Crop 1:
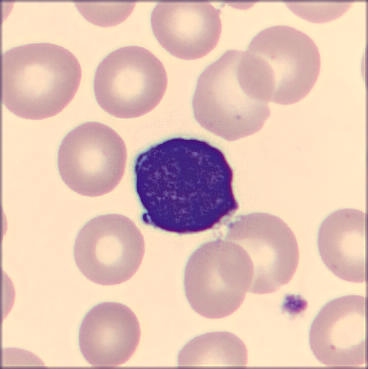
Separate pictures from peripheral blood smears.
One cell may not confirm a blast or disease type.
Sézary cell.
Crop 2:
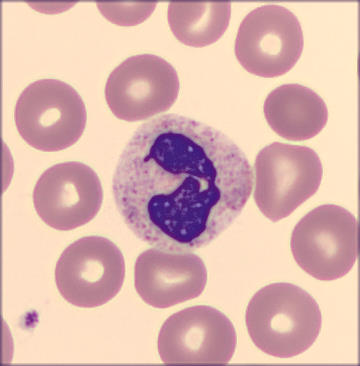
Neutrophil.
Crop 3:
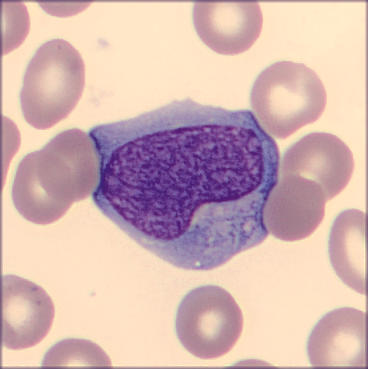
Hyperbasophilic/activated lymphocyte.
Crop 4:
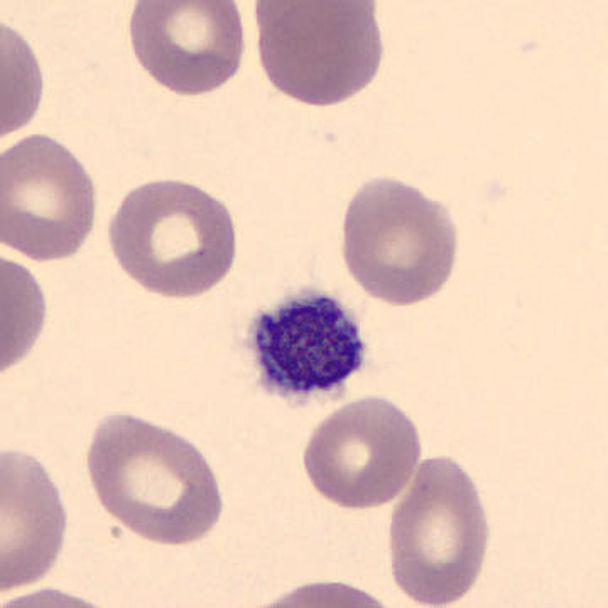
Giant platelet.
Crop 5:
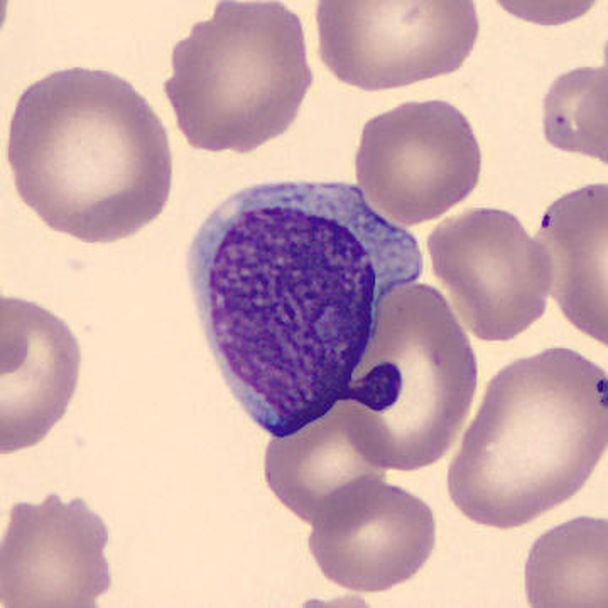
Myeloblast.
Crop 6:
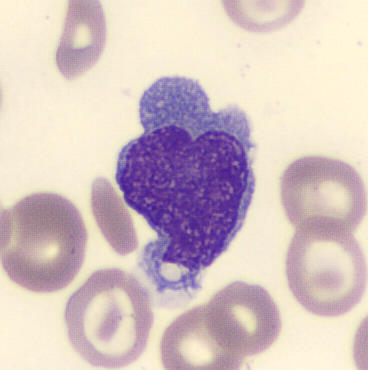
Monocyte.
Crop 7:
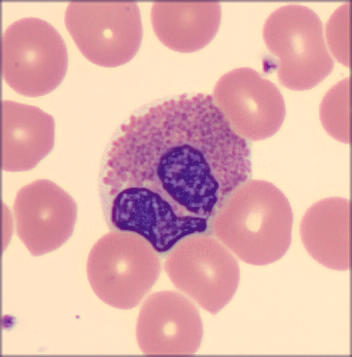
Eosinophil.
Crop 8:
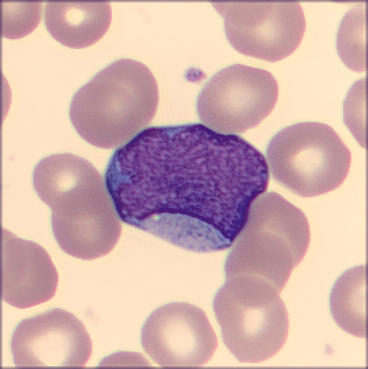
Myeloblast.